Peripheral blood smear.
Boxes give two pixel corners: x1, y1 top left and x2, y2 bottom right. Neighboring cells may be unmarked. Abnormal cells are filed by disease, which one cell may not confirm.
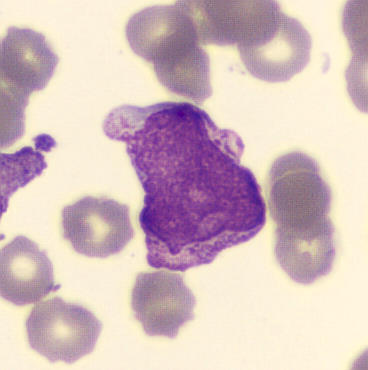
Acute promyelocytic leukemia (AML-M3) cell: x1=104 y1=100 x2=266 y2=272